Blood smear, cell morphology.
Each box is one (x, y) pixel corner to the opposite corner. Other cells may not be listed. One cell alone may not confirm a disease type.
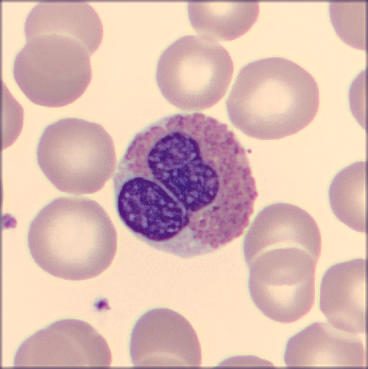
(113, 110) to (258, 260): eosinophil